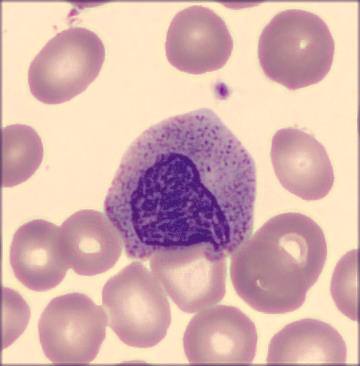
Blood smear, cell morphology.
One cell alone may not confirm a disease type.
Myelocyte.